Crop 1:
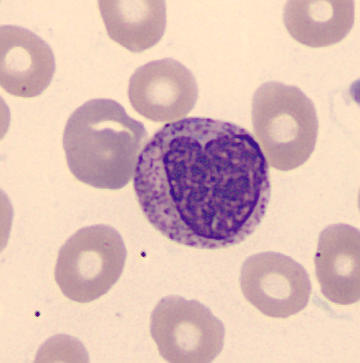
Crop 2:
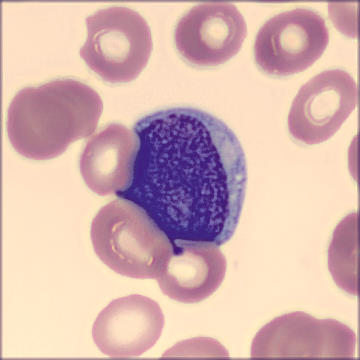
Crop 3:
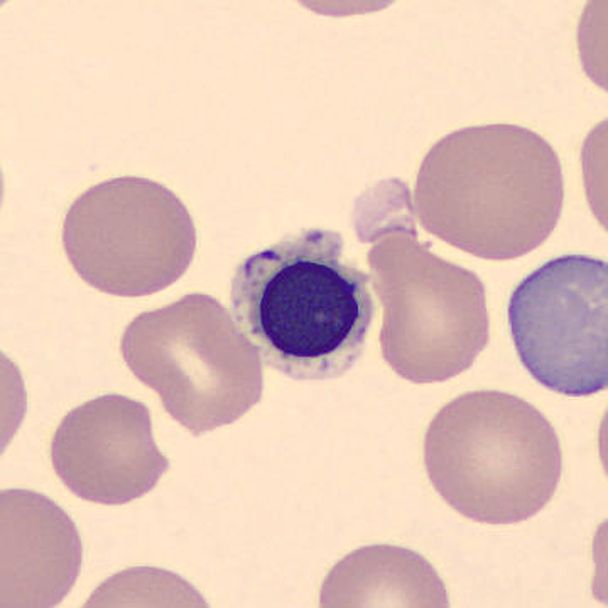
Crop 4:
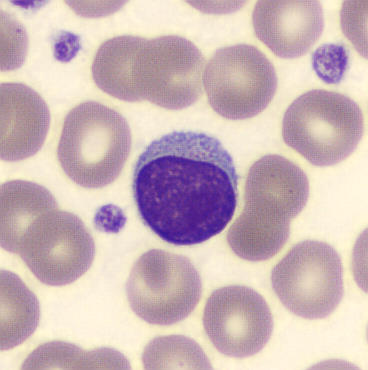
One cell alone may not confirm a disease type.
Separate pictures from peripheral blood smears.
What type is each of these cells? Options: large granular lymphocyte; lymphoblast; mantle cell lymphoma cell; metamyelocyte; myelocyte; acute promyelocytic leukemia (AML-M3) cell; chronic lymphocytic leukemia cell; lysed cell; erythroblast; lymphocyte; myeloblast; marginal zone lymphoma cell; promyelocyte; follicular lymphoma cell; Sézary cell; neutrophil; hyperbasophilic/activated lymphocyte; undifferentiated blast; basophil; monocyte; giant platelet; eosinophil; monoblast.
Crop 1: metamyelocyte
Crop 2: undifferentiated blast
Crop 3: erythroblast
Crop 4: lymphocyte